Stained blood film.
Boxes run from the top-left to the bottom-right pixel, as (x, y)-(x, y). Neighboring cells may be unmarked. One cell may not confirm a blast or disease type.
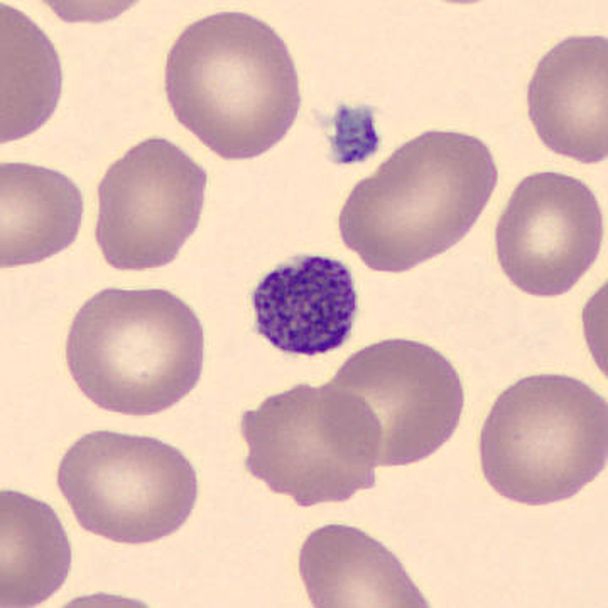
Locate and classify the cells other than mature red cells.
Giant platelet: (249, 254)-(361, 358)